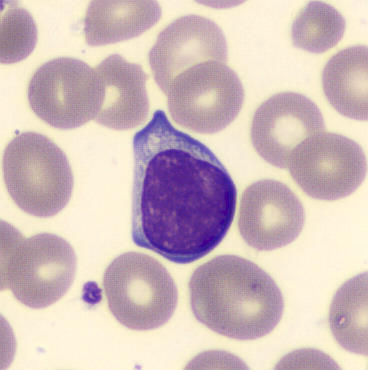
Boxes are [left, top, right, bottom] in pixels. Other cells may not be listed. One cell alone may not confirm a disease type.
Stained blood film.
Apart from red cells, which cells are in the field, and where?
Hyperbasophilic/activated lymphocyte: [128, 110, 239, 265]